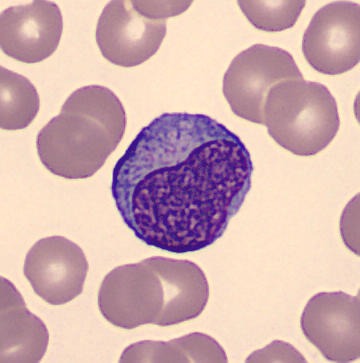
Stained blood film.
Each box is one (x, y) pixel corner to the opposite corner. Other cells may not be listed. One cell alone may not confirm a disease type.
Hyperbasophilic/activated lymphocyte: (109, 109) to (255, 257)